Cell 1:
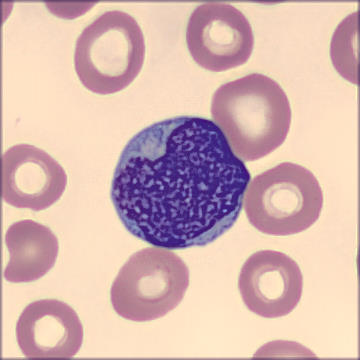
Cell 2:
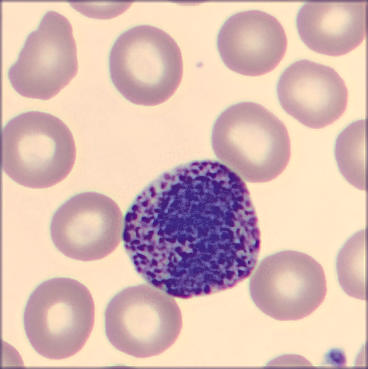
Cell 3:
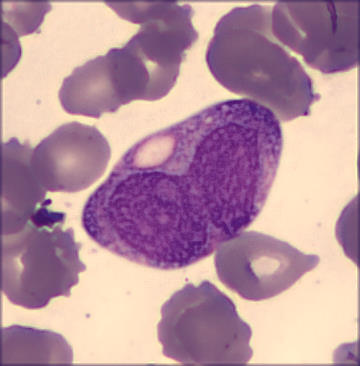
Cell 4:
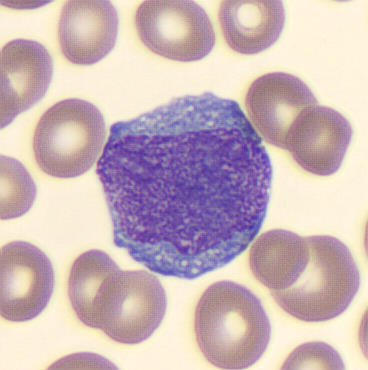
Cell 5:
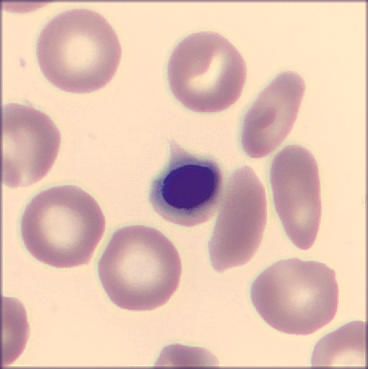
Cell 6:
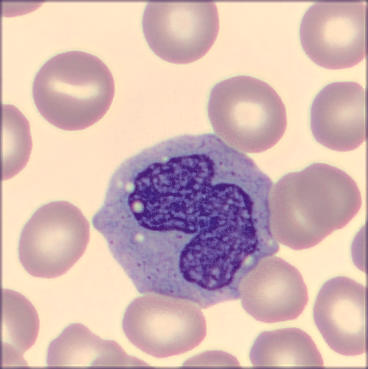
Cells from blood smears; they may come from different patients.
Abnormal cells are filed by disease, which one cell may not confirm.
Cell 1: undifferentiated blast
Cell 2: basophil
Cell 3: acute promyelocytic leukemia (AML-M3) cell
Cell 4: monoblast
Cell 5: erythroblast
Cell 6: monocyte